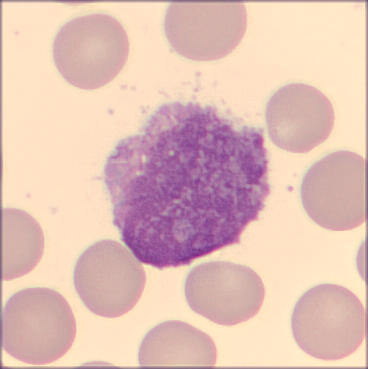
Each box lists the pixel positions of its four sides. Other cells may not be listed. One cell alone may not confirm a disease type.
Stained blood film.
Lysed cell: left=102, top=101, right=271, bottom=269